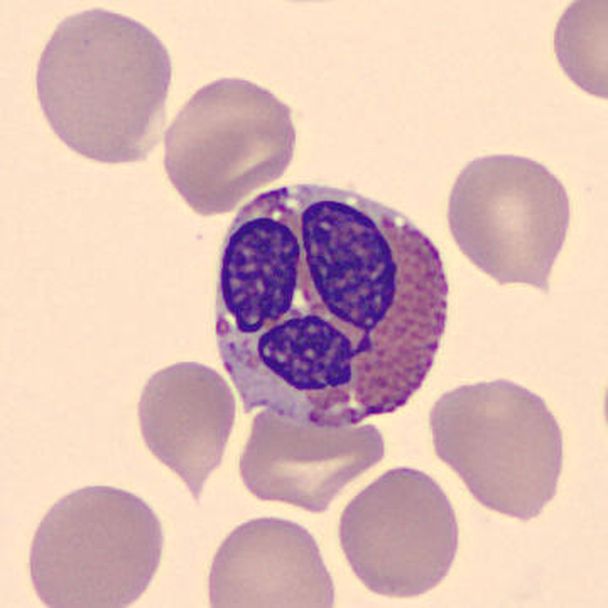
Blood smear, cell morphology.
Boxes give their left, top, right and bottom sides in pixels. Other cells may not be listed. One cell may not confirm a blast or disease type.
Eosinophil: left=213, top=177, right=451, bottom=433